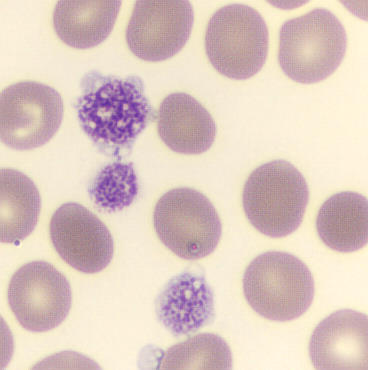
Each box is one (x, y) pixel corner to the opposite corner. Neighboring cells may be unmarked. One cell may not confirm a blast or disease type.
Microscope photo of a blood film.
(76, 70) to (151, 159): giant platelet